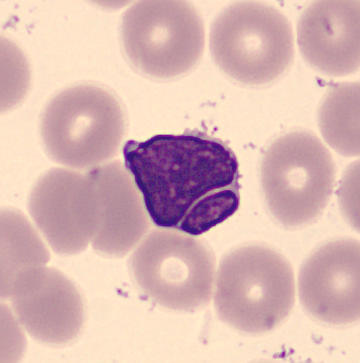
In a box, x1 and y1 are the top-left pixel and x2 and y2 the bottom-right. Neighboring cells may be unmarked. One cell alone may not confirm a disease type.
Peripheral blood smear.
Follicular lymphoma cell or Sézary cell (labeled differently on repeated readings): x1=124 y1=129 x2=242 y2=234